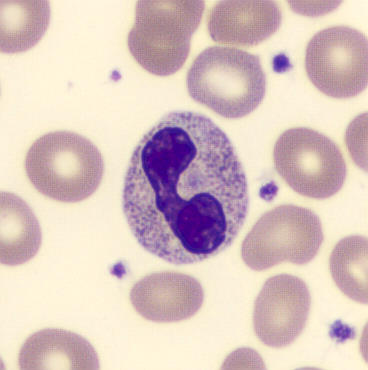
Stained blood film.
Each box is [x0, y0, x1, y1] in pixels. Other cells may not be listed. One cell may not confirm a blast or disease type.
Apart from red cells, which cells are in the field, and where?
Neutrophil: [118, 108, 252, 266]